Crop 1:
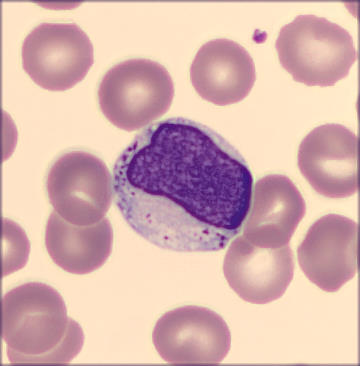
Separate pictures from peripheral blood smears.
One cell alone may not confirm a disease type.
Large granular lymphocyte.
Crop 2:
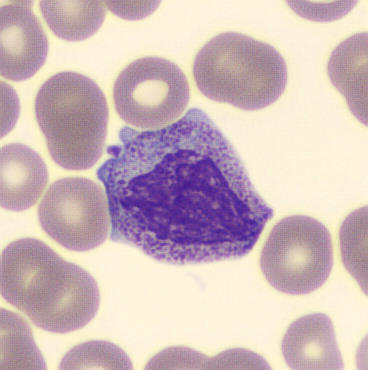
Promyelocyte.
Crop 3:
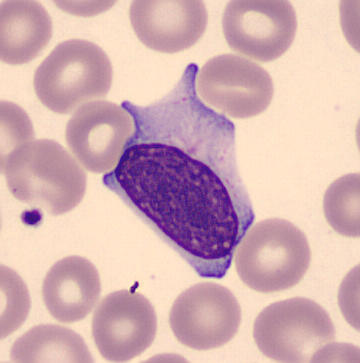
Hyperbasophilic/activated lymphocyte.
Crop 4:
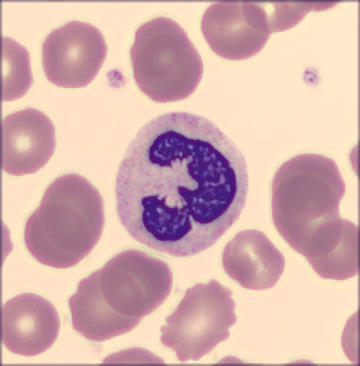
Neutrophil.